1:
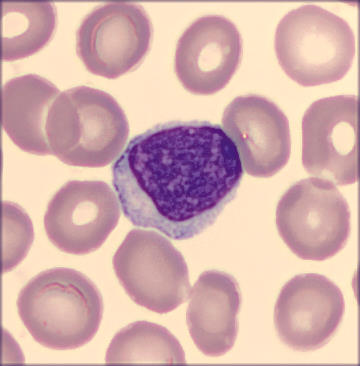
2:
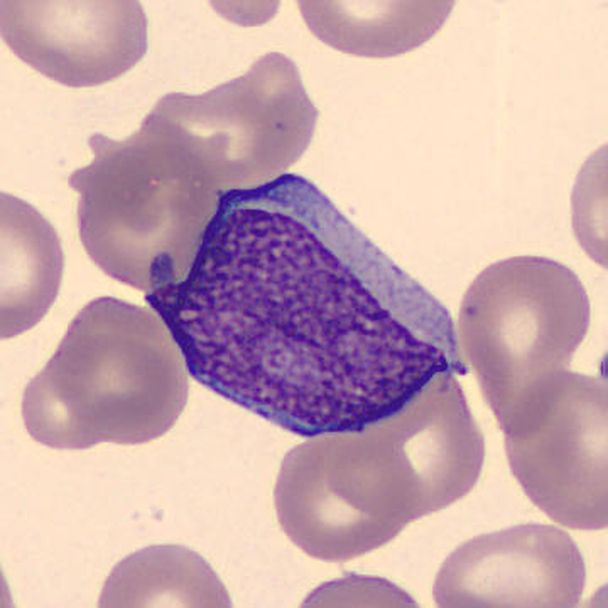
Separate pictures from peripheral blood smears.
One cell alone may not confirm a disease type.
1: chronic lymphocytic leukemia cell
2: myeloblast